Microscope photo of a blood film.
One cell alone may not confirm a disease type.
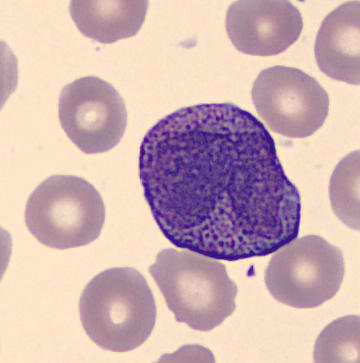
Acute promyelocytic leukemia (AML-M3) cell.